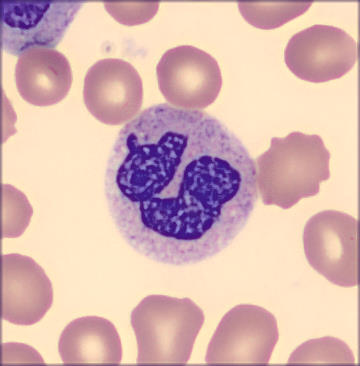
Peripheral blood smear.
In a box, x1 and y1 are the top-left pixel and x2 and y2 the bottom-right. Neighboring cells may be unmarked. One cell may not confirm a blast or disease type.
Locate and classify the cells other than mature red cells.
Neutrophil: x1=100 y1=104 x2=257 y2=267